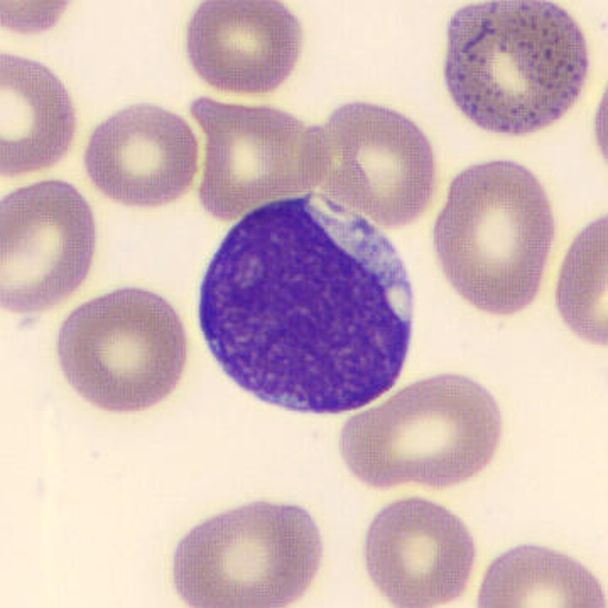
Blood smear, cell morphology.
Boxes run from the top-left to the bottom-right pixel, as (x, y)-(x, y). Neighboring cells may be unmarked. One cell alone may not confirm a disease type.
Undifferentiated blast: (191, 193)-(419, 421)